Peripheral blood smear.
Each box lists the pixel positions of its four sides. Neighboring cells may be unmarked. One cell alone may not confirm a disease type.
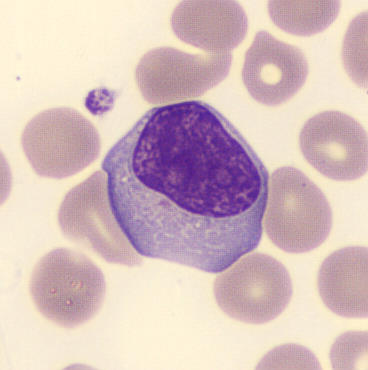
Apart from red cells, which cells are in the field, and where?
Hyperbasophilic/activated lymphocyte: left=100, top=99, right=272, bottom=275